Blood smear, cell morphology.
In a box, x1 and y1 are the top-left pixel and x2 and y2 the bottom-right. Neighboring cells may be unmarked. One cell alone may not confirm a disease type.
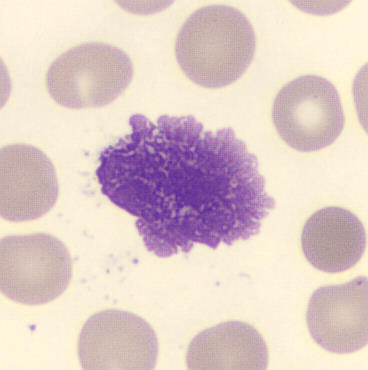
x1=96 y1=108 x2=275 y2=257: lysed cell